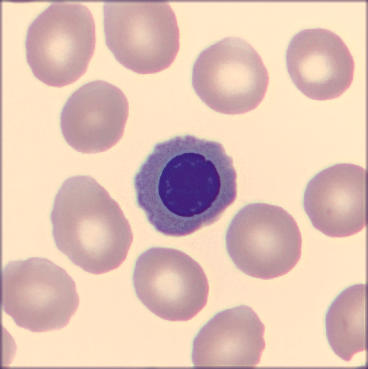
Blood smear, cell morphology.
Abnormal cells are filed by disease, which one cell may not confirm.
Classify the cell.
Erythroblast.